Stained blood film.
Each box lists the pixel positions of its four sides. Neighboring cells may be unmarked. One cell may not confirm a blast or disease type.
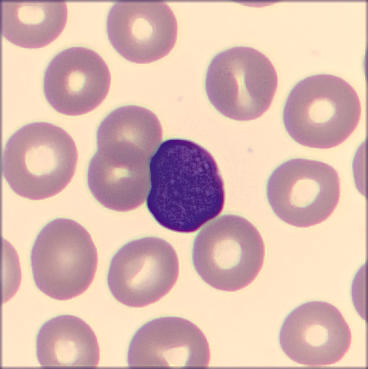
Follicular lymphoma cell: left=145, top=136, right=224, bottom=232